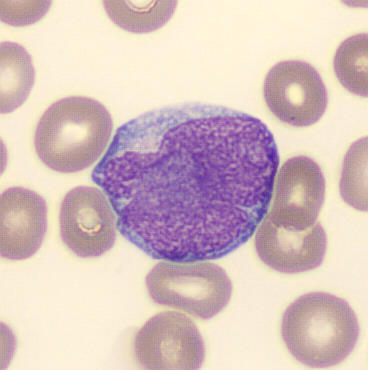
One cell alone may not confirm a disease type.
Blood smear, cell morphology.
Monoblast.